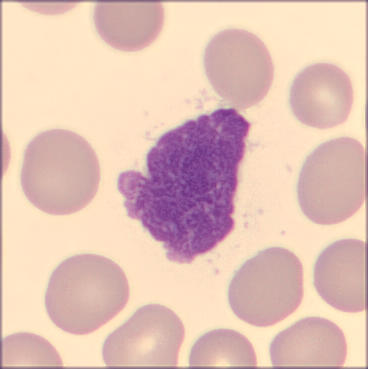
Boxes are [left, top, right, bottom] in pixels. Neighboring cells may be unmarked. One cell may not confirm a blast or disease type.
Stained blood film.
[119, 107, 250, 264]: lysed cell